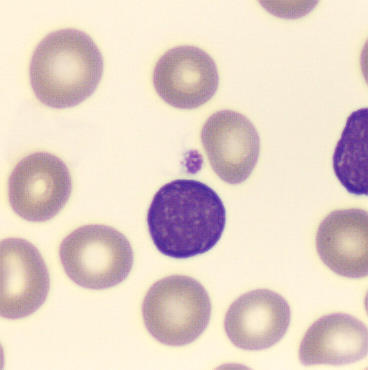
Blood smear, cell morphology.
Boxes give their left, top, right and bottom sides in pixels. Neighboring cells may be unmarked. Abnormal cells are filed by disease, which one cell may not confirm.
left=144, top=174, right=228, bottom=259: follicular lymphoma cell